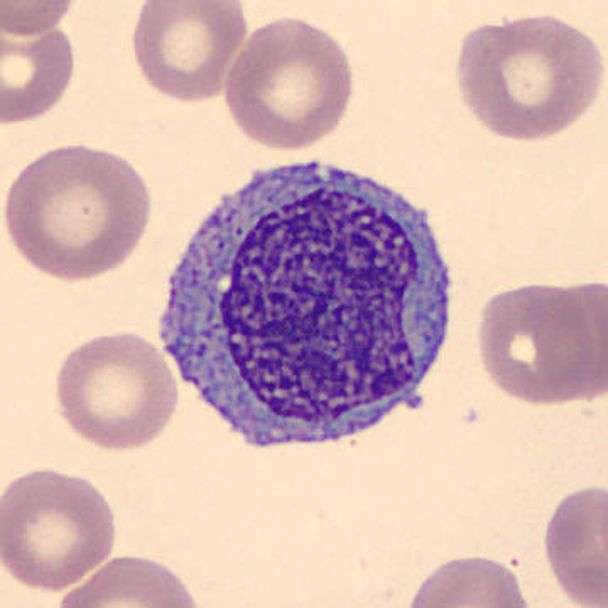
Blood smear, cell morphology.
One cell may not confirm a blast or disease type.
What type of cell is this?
This is a monoblast.